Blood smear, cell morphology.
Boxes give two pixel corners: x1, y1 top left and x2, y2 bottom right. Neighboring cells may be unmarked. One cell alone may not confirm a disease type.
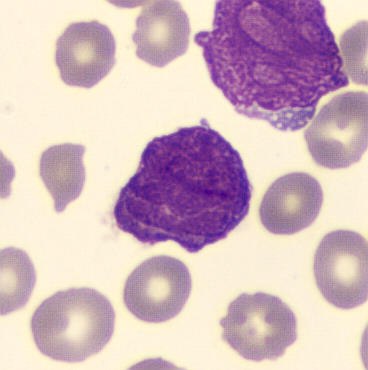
x1=108 y1=121 x2=255 y2=255: acute promyelocytic leukemia (AML-M3) cell
x1=197 y1=0 x2=347 y2=137: acute promyelocytic leukemia (AML-M3) cell